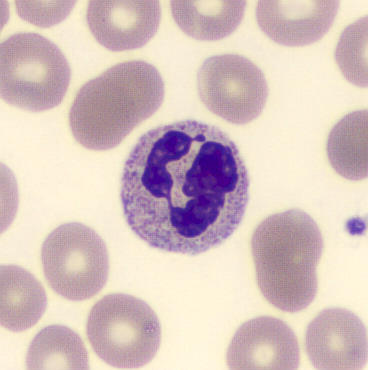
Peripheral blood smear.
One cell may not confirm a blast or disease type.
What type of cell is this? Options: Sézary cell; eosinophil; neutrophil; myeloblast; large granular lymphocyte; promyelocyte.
Neutrophil.